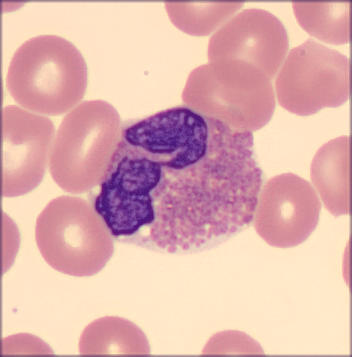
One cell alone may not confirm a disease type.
Peripheral blood smear.
This is an eosinophil.